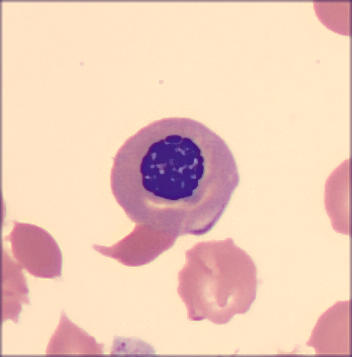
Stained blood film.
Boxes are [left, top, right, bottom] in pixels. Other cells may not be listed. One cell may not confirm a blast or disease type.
Erythroblast: [111, 114, 238, 237]